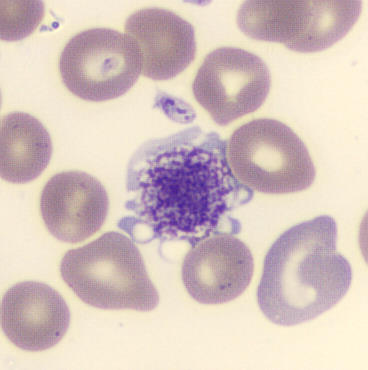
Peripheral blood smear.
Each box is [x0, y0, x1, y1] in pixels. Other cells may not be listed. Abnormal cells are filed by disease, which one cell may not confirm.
Giant platelet: [121, 126, 244, 247]